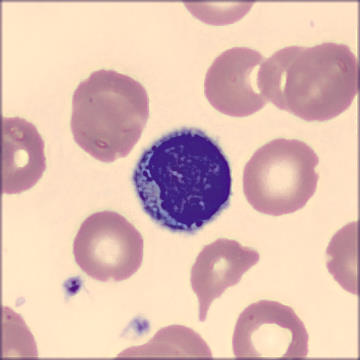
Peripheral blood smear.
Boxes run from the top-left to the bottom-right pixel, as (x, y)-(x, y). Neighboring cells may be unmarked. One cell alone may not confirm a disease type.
(131, 124)-(233, 235): large granular lymphocyte